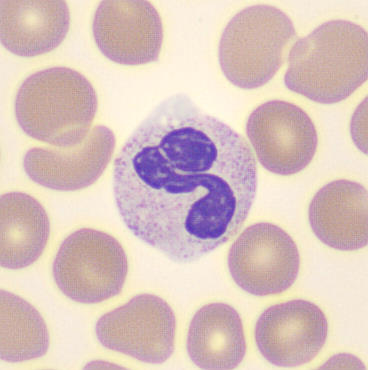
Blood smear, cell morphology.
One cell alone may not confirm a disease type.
This is a neutrophil.